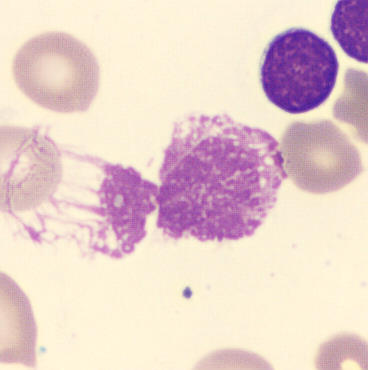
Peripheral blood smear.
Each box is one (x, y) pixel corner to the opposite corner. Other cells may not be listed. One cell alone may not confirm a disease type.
Lysed cell: (154, 107) to (284, 244)